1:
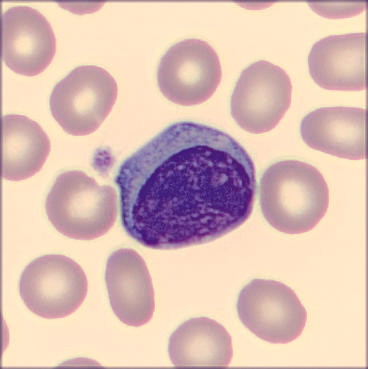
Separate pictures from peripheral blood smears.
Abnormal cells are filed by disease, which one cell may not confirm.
Chronic lymphocytic leukemia cell.
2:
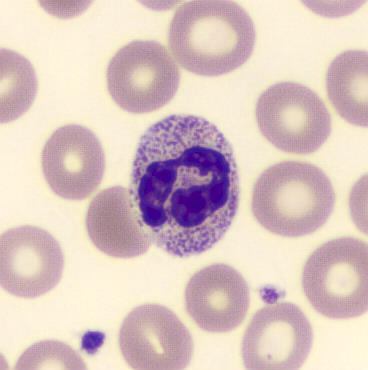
Neutrophil.
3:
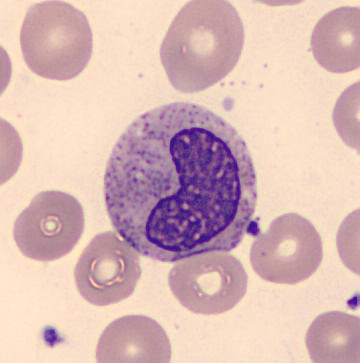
Metamyelocyte.
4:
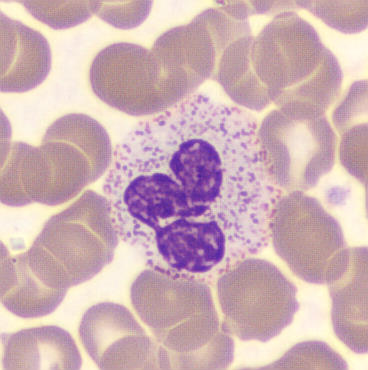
Neutrophil.